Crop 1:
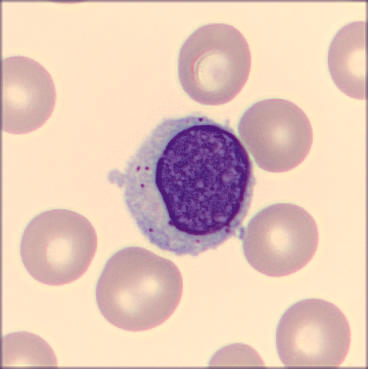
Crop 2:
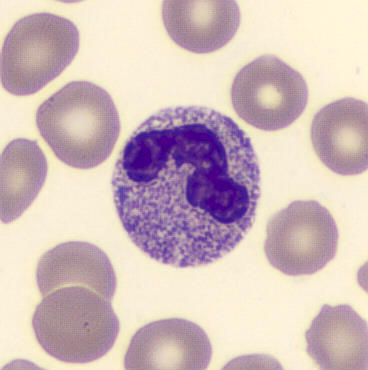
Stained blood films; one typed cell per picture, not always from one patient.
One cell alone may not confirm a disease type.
Crop 1: large granular lymphocyte
Crop 2: neutrophil